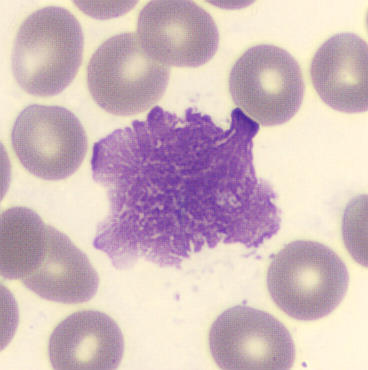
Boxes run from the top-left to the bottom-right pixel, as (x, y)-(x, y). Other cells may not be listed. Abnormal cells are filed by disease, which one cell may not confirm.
Microscope photo of a blood film.
Lysed cell: (87, 103)-(281, 272)